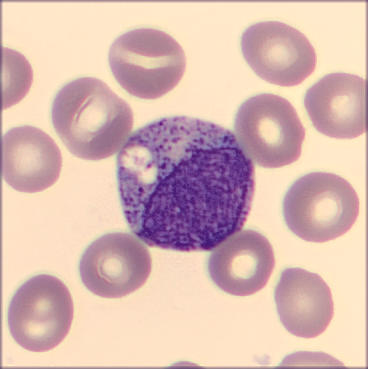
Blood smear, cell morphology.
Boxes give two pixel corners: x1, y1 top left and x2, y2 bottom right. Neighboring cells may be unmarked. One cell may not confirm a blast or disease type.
x1=114 y1=113 x2=256 y2=254: myelocyte